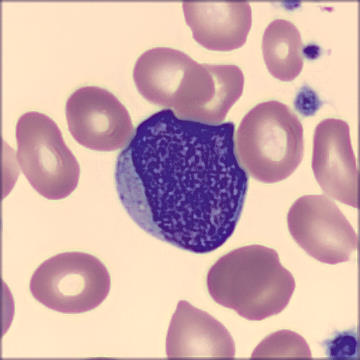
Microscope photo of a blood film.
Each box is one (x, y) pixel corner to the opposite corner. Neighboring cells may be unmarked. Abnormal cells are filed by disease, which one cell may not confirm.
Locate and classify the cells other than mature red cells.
Undifferentiated blast: (113, 107) to (251, 254)
Undifferentiated blast: (320, 327) to (359, 359)